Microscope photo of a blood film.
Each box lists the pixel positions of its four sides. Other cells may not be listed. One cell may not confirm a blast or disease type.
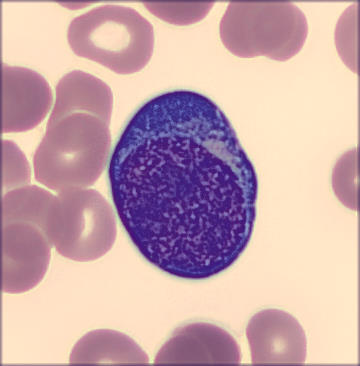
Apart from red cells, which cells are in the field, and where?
Hyperbasophilic/activated lymphocyte: left=107, top=86, right=259, bottom=284